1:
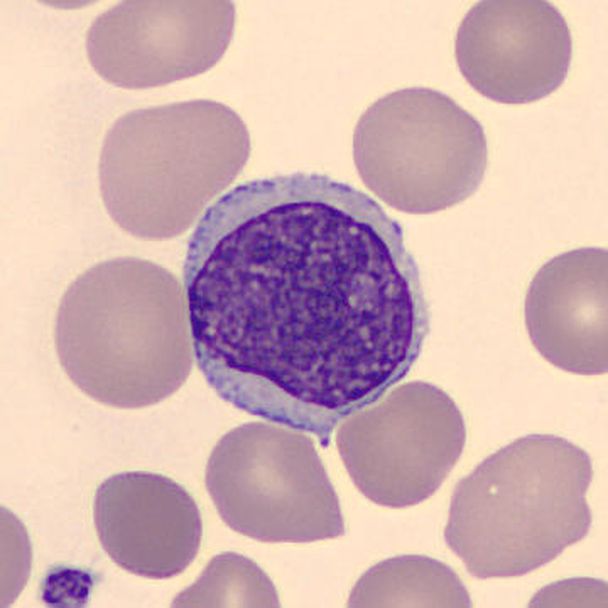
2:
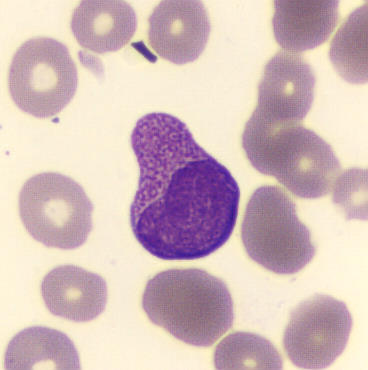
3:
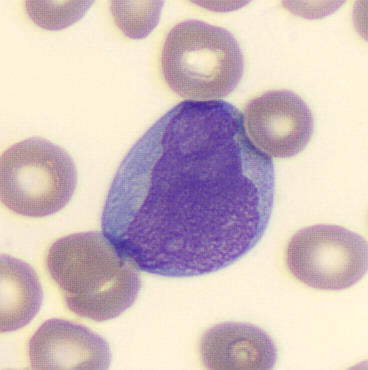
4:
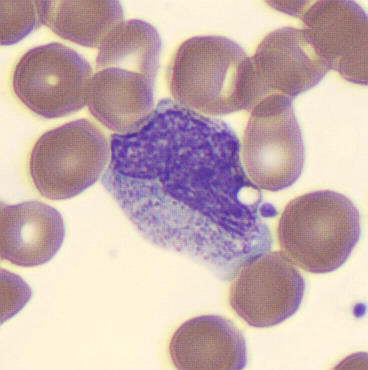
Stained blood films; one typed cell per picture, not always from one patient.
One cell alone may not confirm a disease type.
1: marginal zone lymphoma cell
2: acute promyelocytic leukemia (AML-M3) cell
3: myeloblast
4: metamyelocyte